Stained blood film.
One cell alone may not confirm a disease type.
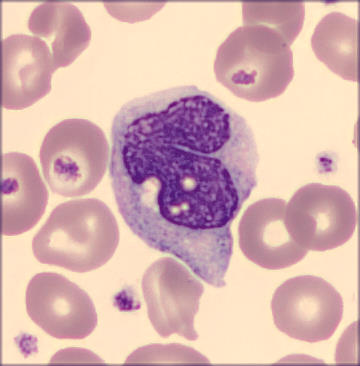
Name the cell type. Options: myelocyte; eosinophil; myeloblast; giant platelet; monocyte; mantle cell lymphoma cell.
Monocyte.